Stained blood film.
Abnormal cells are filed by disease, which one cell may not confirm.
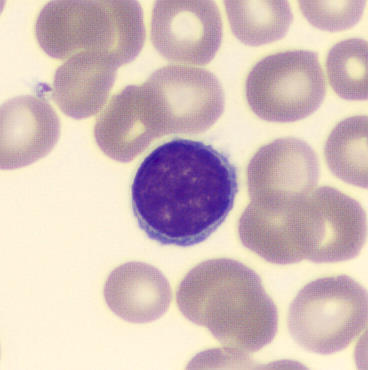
Classified as a marginal zone lymphoma cell.